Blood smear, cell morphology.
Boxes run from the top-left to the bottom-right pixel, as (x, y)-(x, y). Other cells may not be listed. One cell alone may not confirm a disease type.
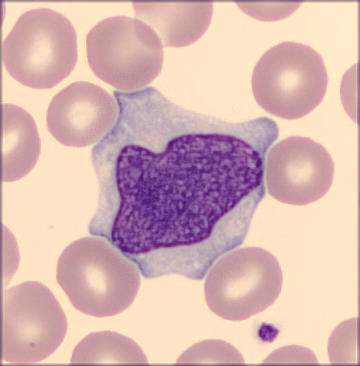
Monocyte: (87, 89)-(274, 279)